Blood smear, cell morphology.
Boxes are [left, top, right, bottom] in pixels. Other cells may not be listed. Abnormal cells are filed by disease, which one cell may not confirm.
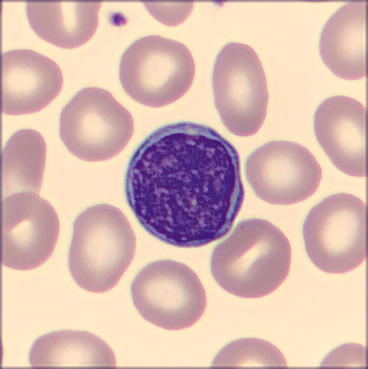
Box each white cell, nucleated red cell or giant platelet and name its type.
Chronic lymphocytic leukemia cell: [124, 118, 243, 250]